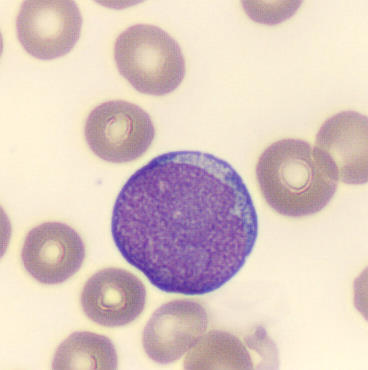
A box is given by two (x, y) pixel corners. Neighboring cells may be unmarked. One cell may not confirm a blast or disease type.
Peripheral blood smear.
Undifferentiated blast: (109, 144)-(261, 295)